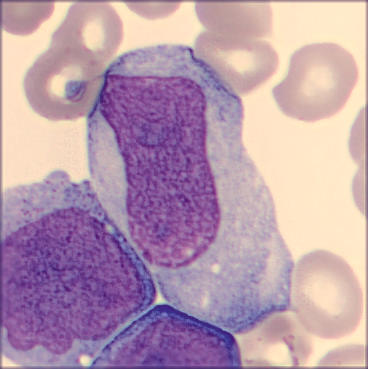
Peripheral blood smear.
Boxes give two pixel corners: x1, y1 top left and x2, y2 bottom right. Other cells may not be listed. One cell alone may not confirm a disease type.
Monoblast: x1=0 y1=179 x2=100 y2=353
Monoblast: x1=86 y1=43 x2=277 y2=321